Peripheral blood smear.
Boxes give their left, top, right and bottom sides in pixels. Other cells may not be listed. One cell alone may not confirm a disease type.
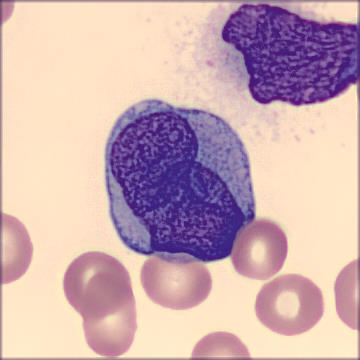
left=101, top=98, right=257, bottom=265: acute promyelocytic leukemia (AML-M3) cell
left=202, top=0, right=360, bottom=103: lysed cell